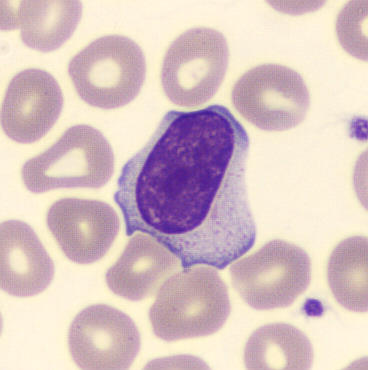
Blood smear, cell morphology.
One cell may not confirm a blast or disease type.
Cell type: hyperbasophilic/activated lymphocyte.